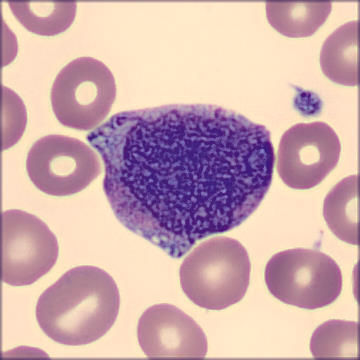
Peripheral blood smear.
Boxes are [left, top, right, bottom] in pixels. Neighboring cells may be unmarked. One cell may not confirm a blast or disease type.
[90, 99, 277, 260]: acute promyelocytic leukemia (AML-M3) cell